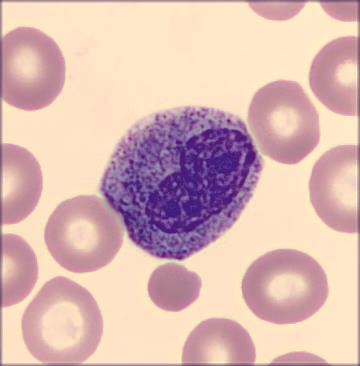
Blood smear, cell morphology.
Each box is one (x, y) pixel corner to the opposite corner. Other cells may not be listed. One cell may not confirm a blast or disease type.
Metamyelocyte: (100, 103) to (263, 260)